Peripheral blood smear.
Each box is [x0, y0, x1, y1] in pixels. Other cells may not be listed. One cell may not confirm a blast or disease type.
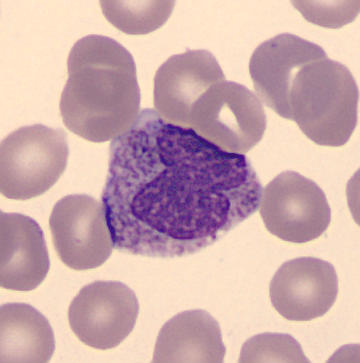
Metamyelocyte: [98, 108, 261, 259]